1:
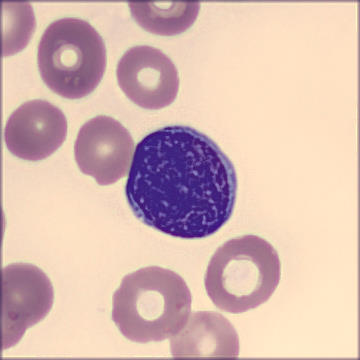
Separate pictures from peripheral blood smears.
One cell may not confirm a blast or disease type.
Undifferentiated blast.
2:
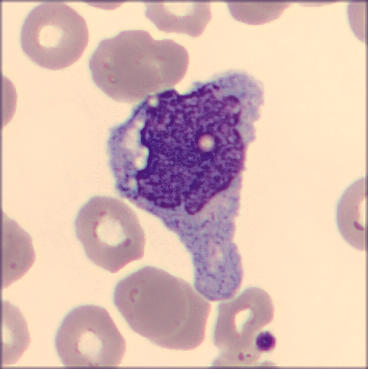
Monocyte.
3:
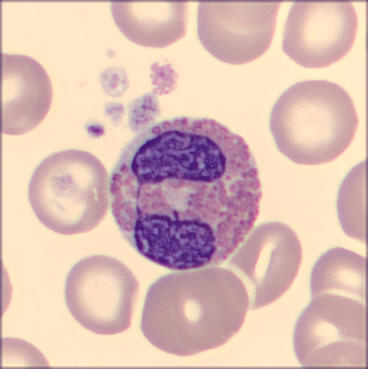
Eosinophil.
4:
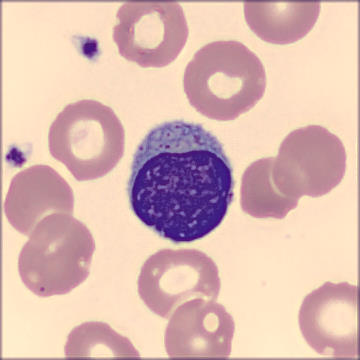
Large granular lymphocyte.
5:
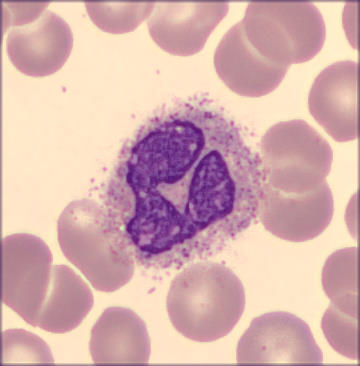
Lysed cell.
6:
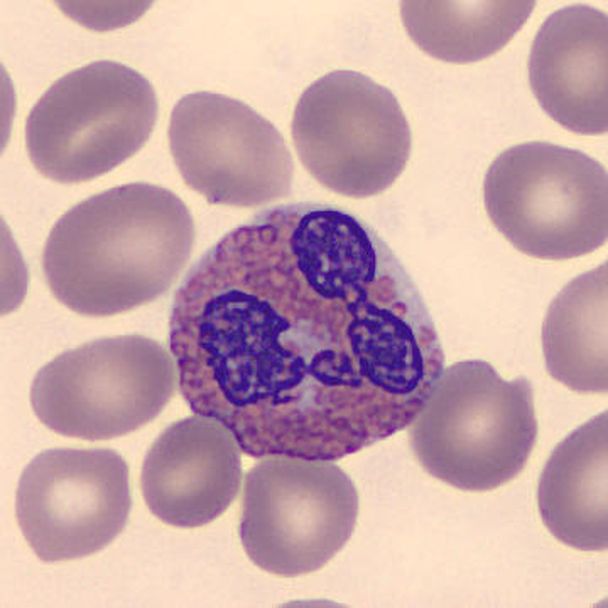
Eosinophil.
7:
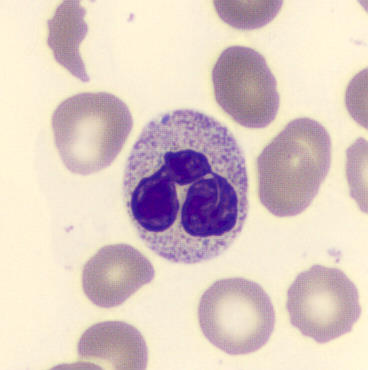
Neutrophil.
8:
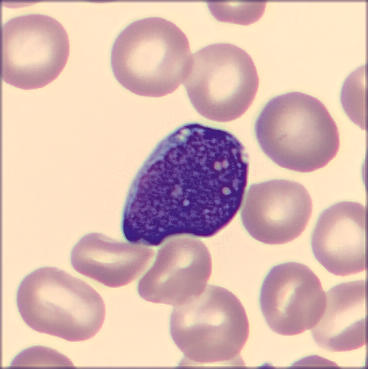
Lymphoblast.